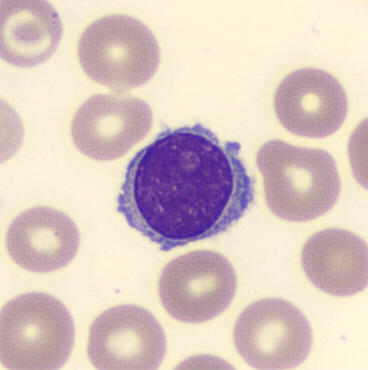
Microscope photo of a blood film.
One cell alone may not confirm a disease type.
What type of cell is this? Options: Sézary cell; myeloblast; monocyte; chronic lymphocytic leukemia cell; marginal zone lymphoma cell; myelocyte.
Marginal zone lymphoma cell.